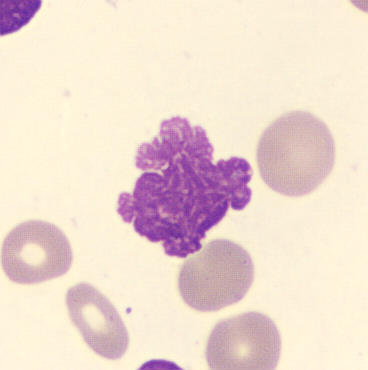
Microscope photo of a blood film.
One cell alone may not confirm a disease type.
The cell is a lysed cell.